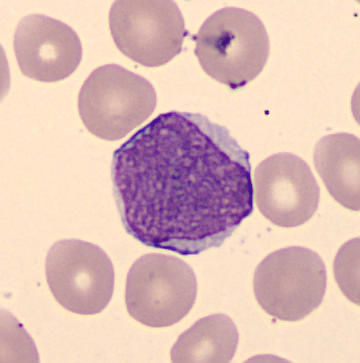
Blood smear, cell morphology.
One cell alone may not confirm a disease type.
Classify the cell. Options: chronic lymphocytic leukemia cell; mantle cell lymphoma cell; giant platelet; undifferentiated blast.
Mantle cell lymphoma cell.